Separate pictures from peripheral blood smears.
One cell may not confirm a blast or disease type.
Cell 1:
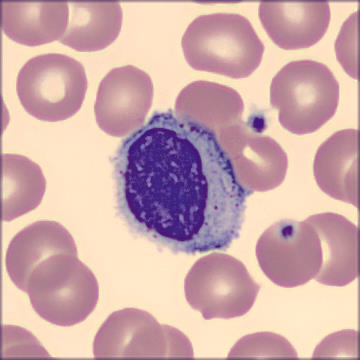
Large granular lymphocyte.
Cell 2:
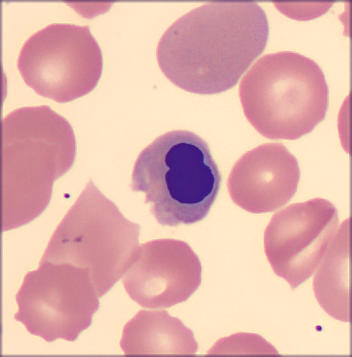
Erythroblast.
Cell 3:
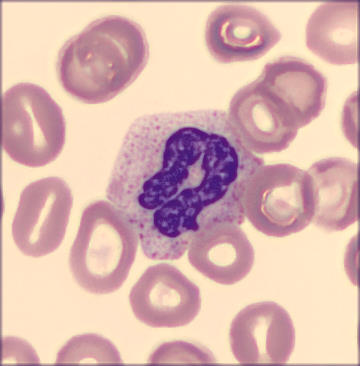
Neutrophil.
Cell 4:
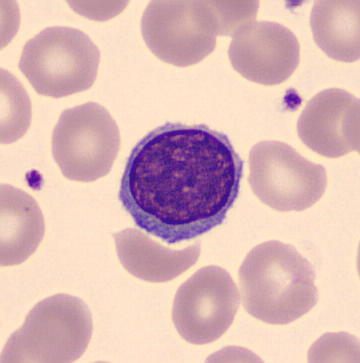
Marginal zone lymphoma cell.
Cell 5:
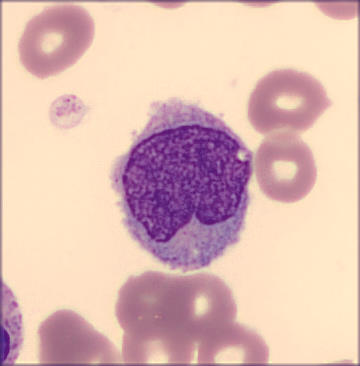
Monocyte.
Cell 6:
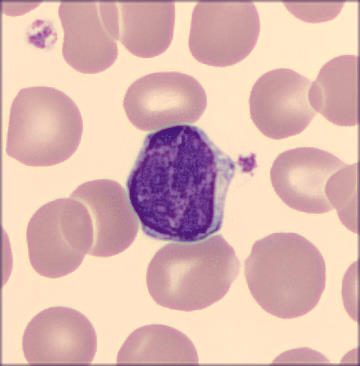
Chronic lymphocytic leukemia cell.